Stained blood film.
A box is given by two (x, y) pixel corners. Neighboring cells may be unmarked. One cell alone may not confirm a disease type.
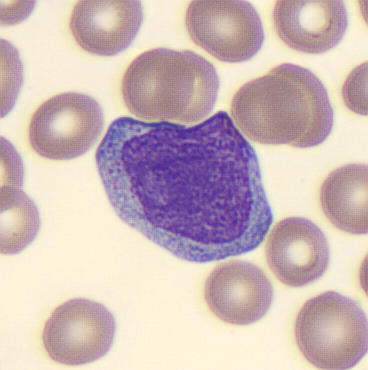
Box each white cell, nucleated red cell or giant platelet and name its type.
Myeloblast: (92, 102)-(272, 266)